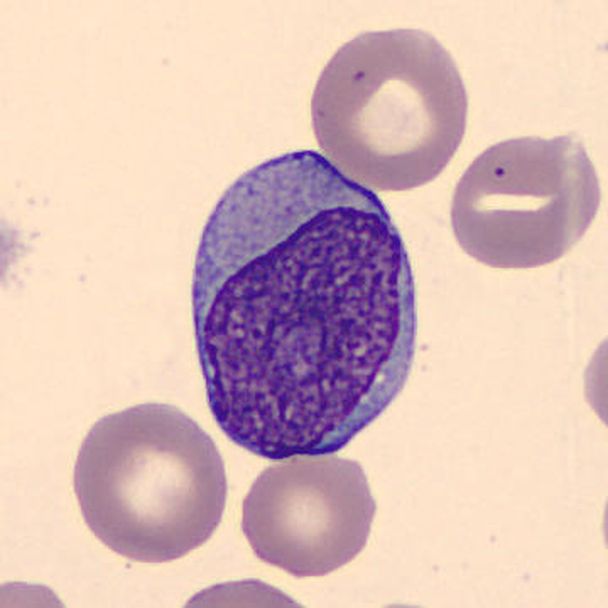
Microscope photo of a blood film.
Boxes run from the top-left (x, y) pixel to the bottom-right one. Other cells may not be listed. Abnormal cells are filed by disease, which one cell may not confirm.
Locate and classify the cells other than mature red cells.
Myeloblast: (187, 148) to (423, 460)